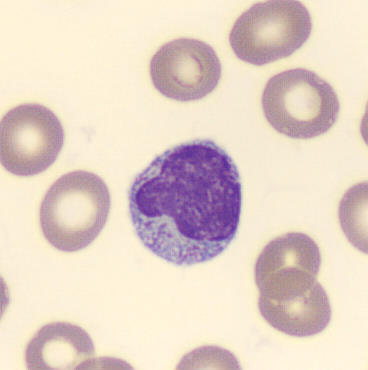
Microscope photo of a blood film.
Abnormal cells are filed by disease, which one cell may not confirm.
Cell type: large granular lymphocyte.